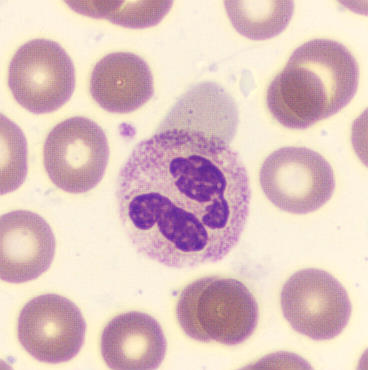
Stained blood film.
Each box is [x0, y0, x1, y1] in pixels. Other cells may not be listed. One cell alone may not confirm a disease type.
Neutrophil: [112, 124, 254, 271]